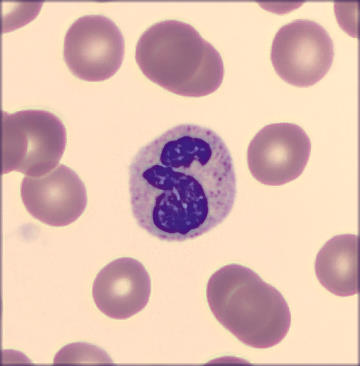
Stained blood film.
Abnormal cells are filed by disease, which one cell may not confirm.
Classified as a neutrophil.